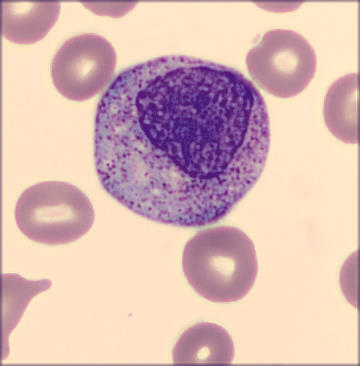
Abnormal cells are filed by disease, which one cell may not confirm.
Blood smear, cell morphology.
Cell type: myelocyte.